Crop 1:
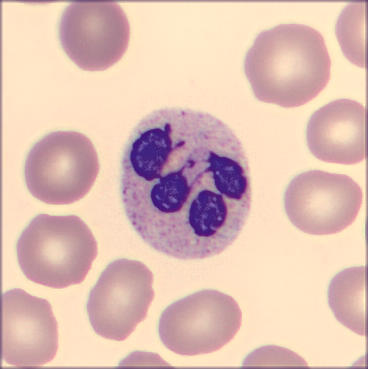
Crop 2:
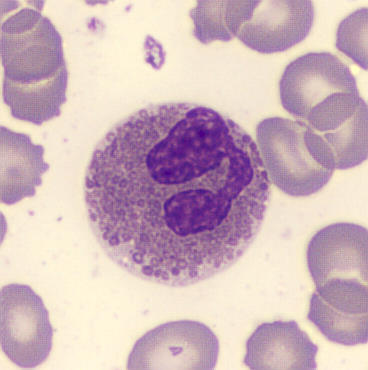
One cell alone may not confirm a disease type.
Separate pictures from peripheral blood smears.
Crop 1: neutrophil
Crop 2: eosinophil